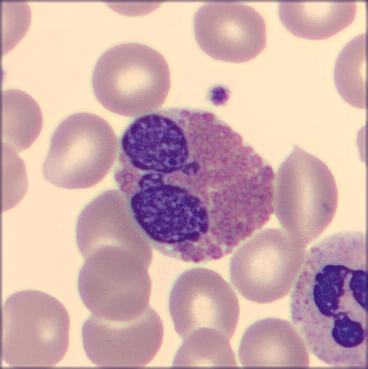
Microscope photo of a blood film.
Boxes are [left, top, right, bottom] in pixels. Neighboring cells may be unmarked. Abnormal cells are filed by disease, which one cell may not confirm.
Eosinophil: [114, 105, 275, 263]
Neutrophil: [296, 213, 368, 369]